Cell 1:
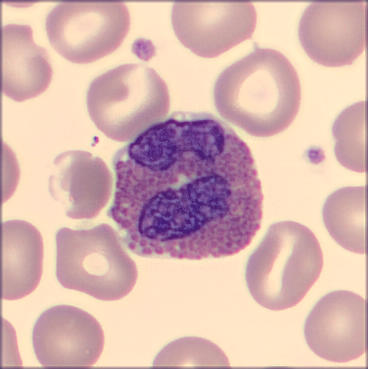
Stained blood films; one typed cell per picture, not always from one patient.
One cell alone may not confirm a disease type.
Eosinophil.
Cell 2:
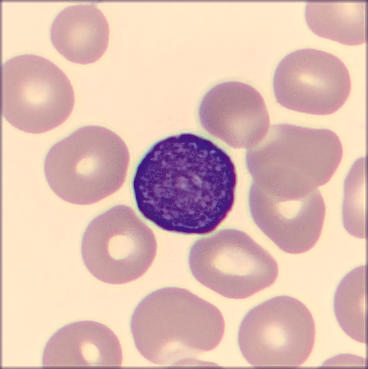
Lymphoblast.
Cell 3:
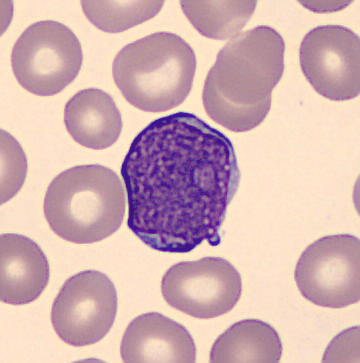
Lymphoblast.
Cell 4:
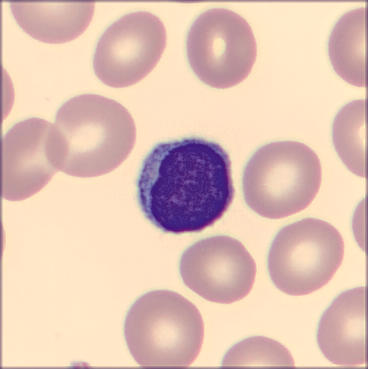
Lymphocyte.
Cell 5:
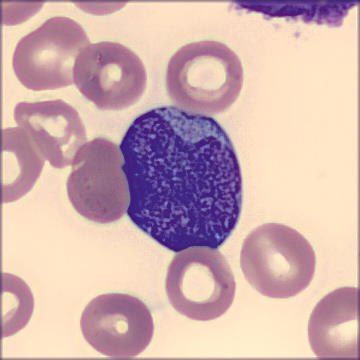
Monoblast.
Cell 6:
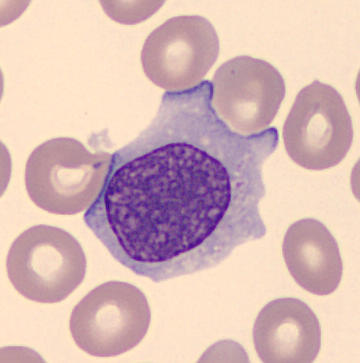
Hyperbasophilic/activated lymphocyte.